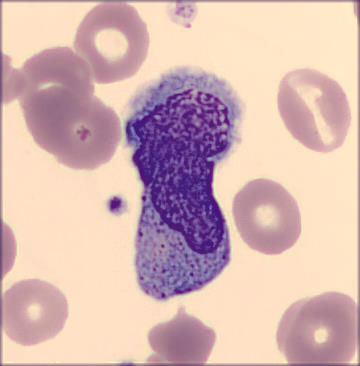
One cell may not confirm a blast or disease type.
Microscope photo of a blood film.
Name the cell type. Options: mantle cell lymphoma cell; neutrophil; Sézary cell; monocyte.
This is a monocyte.